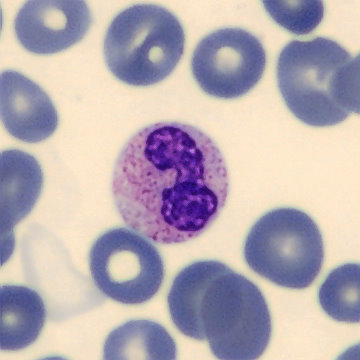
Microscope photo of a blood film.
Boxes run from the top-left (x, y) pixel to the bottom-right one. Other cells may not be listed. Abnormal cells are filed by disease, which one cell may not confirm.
(109, 118) to (232, 246): neutrophil